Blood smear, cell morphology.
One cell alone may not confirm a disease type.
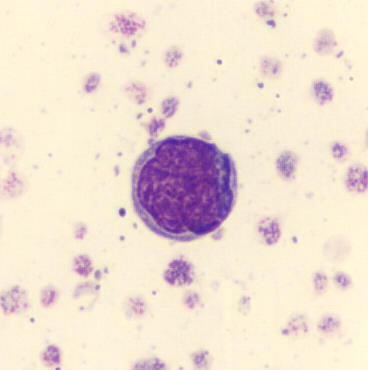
This is a Sézary cell.